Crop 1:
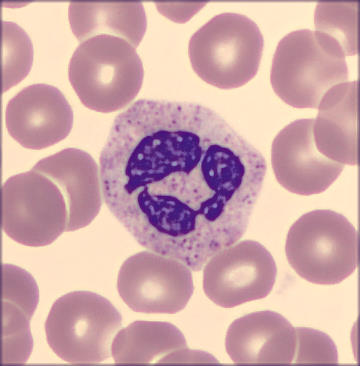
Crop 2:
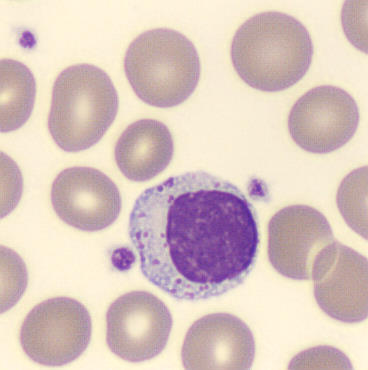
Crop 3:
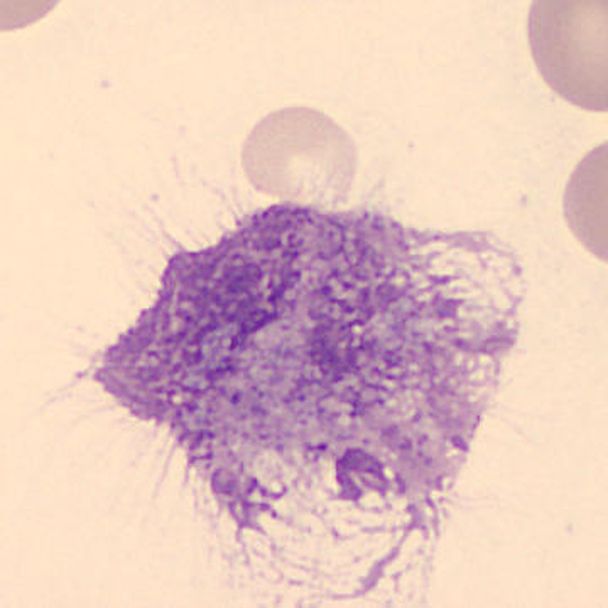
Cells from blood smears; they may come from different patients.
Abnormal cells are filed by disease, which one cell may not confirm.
Crop 1: neutrophil
Crop 2: large granular lymphocyte
Crop 3: lysed cell